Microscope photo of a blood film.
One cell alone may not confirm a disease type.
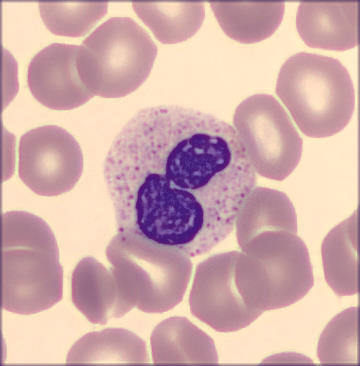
This is a neutrophil.